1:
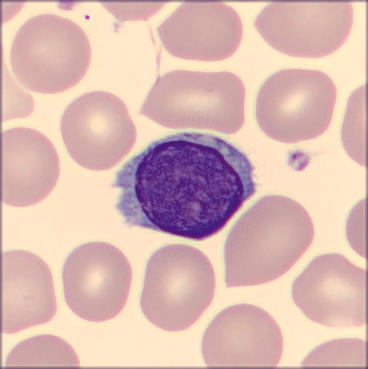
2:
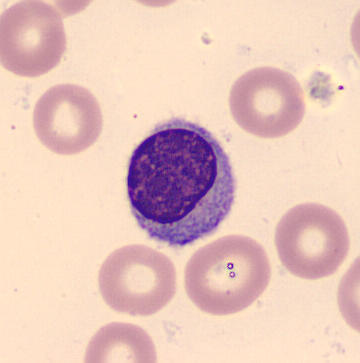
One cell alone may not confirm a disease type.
Stained blood films; one typed cell per picture, not always from one patient.
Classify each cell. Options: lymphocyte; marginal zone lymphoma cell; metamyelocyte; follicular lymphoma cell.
1: marginal zone lymphoma cell
2: marginal zone lymphoma cell